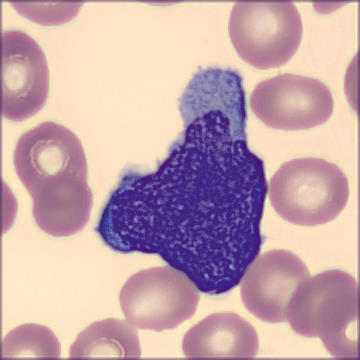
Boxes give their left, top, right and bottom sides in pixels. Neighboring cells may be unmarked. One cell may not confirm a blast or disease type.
Microscope photo of a blood film.
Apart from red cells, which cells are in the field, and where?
Undifferentiated blast: left=97, top=67, right=267, bottom=297